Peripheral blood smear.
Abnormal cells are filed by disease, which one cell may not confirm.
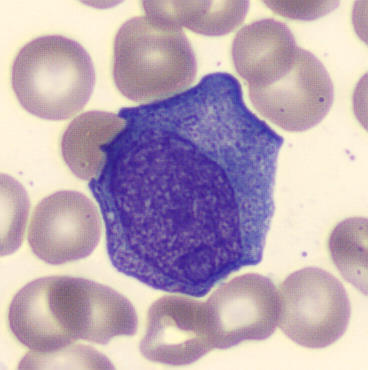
Cell type: hyperbasophilic/activated lymphocyte.